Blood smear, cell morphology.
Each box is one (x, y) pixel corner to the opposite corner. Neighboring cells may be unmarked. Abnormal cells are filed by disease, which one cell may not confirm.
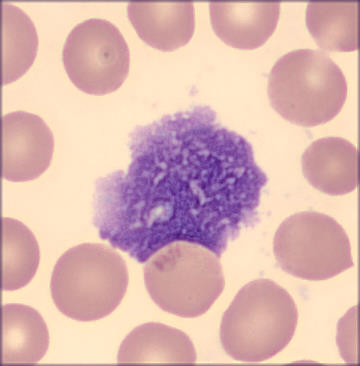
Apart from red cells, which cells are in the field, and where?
Lysed cell: (91, 104) to (267, 267)